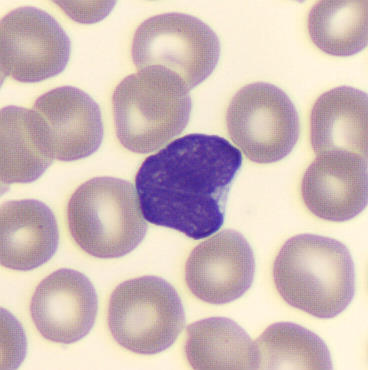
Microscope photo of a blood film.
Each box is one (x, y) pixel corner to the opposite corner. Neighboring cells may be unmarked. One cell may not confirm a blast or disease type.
(132, 130) to (244, 240): follicular lymphoma cell